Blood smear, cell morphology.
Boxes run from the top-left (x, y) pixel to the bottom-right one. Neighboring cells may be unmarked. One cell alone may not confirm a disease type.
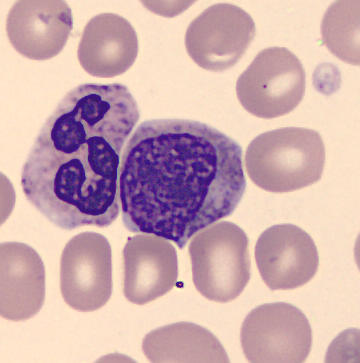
Neutrophil: (10, 63) to (128, 214)
Myelocyte: (120, 115) to (243, 246)